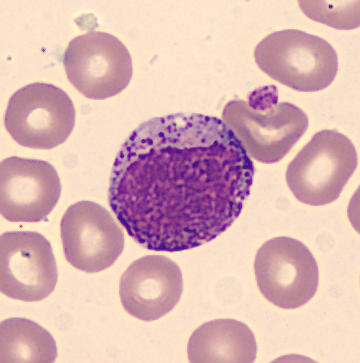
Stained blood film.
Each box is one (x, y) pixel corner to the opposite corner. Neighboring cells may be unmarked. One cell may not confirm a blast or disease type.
Myelocyte: (105, 110) to (255, 255)